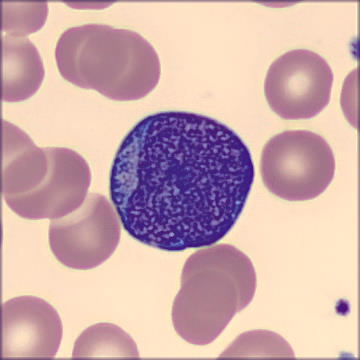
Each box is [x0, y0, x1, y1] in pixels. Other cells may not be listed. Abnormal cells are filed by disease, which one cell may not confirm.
Peripheral blood smear.
[107, 109, 255, 252]: myeloblast